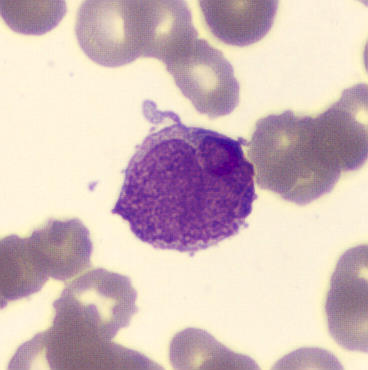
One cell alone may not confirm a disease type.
Peripheral blood smear.
Acute promyelocytic leukemia (AML-M3) cell.